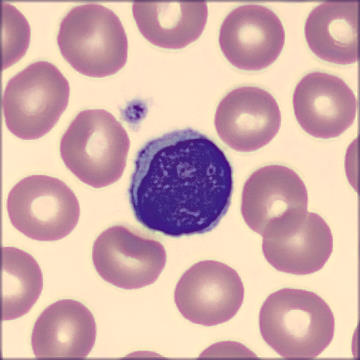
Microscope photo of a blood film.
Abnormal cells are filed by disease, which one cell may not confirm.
Chronic lymphocytic leukemia cell.